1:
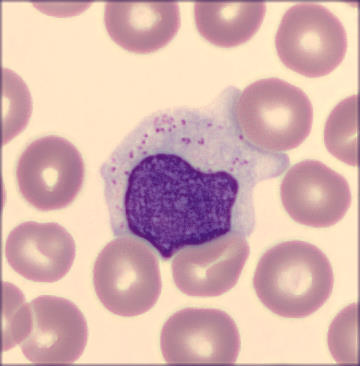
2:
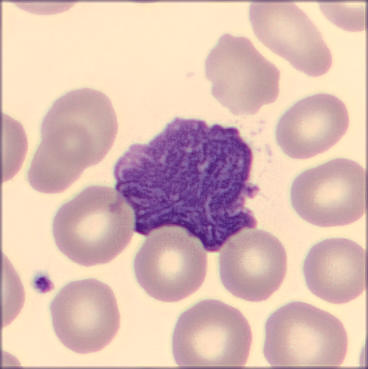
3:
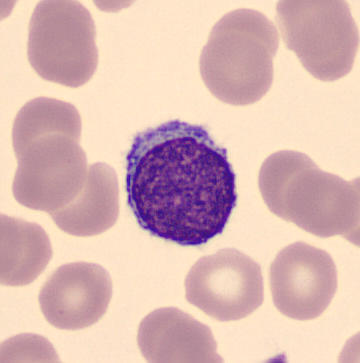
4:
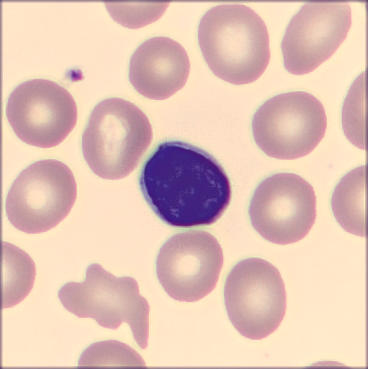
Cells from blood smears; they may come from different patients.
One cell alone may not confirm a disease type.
1: large granular lymphocyte
2: lysed cell
3: marginal zone lymphoma cell
4: chronic lymphocytic leukemia cell